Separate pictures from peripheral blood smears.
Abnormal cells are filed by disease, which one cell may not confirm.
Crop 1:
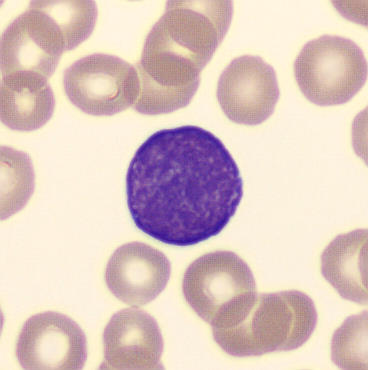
Mantle cell lymphoma cell.
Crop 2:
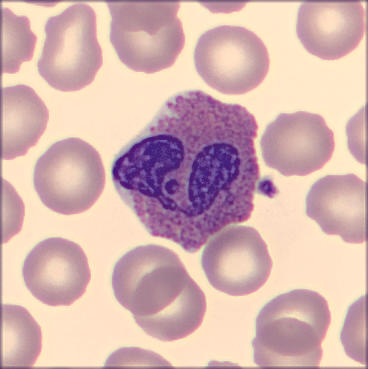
Eosinophil.
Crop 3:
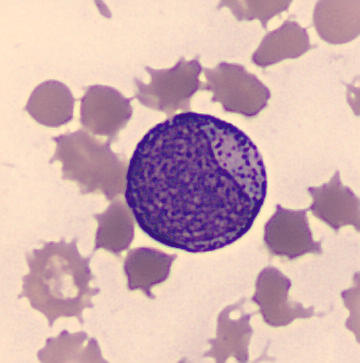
Large granular lymphocyte.
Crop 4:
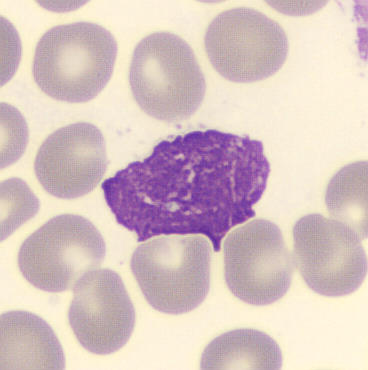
Lysed cell.
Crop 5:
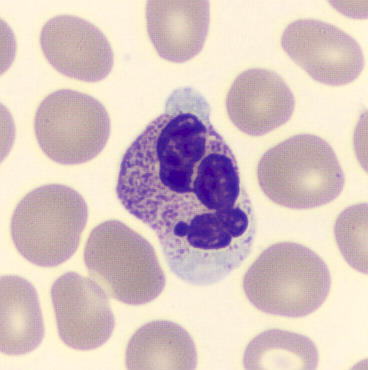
Neutrophil.
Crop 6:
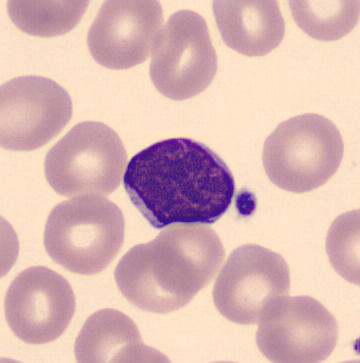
Chronic lymphocytic leukemia cell.